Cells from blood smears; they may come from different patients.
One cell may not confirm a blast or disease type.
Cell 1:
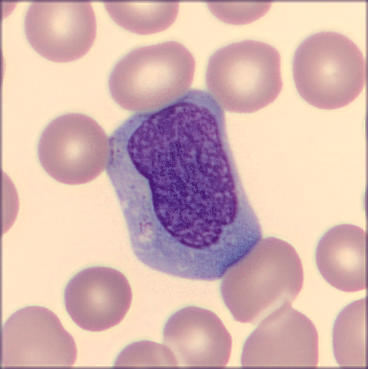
Hyperbasophilic/activated lymphocyte.
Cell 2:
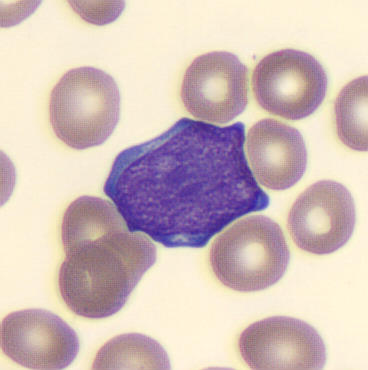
Undifferentiated blast.
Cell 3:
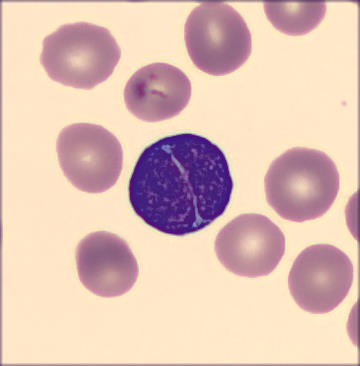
Follicular lymphoma cell.